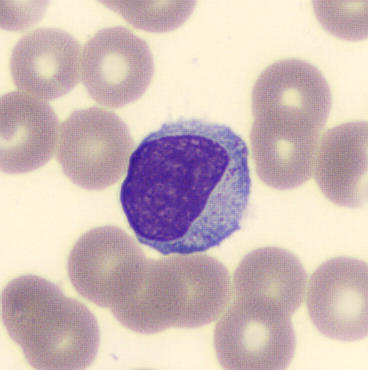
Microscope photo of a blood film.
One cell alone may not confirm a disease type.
The cell is a hyperbasophilic/activated lymphocyte.